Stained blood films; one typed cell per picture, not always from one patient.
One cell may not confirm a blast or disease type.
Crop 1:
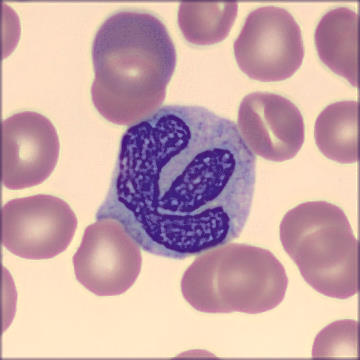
Monocyte.
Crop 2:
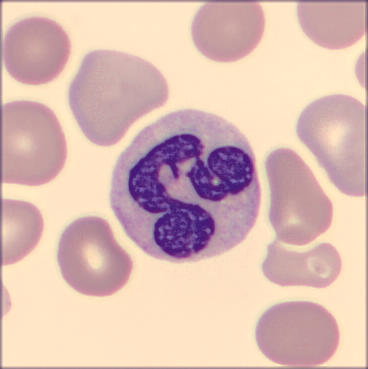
Neutrophil.
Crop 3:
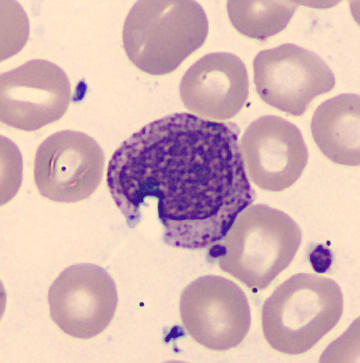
Myelocyte.
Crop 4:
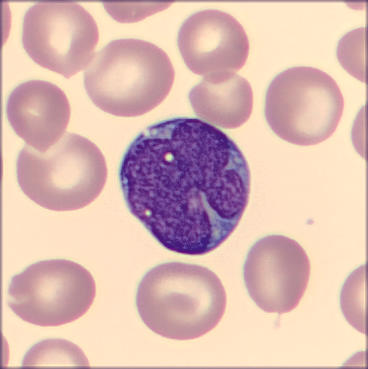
Lymphoblast.
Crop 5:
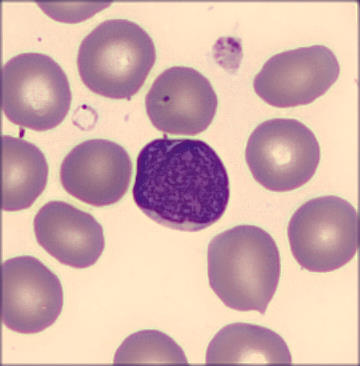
Follicular lymphoma cell.
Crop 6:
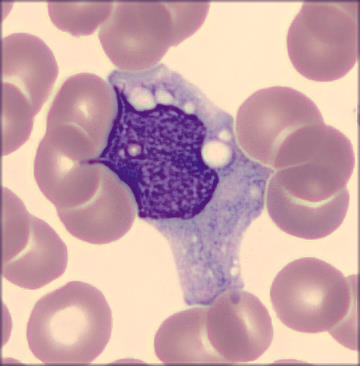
Monocyte.